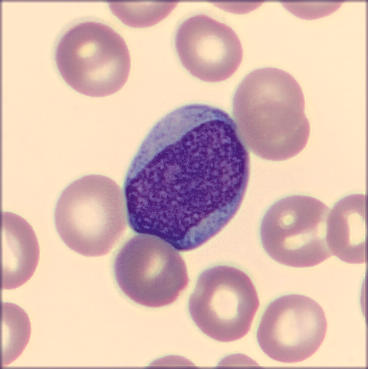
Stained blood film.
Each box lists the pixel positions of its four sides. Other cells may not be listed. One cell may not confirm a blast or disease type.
Lymphoblast: left=122, top=101, right=251, bottom=252